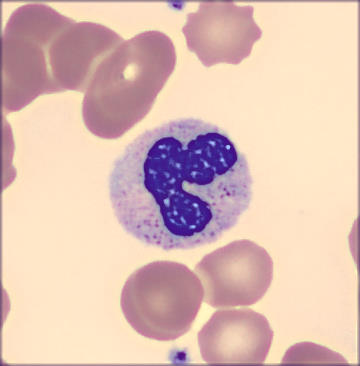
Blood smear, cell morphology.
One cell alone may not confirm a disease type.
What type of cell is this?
This is a neutrophil.